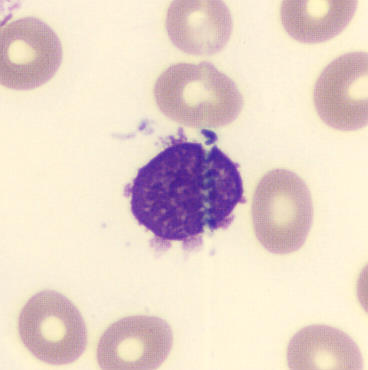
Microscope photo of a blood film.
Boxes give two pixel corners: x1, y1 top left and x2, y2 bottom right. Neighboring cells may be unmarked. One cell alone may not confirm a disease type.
x1=124 y1=126 x2=246 y2=253: mantle cell lymphoma cell